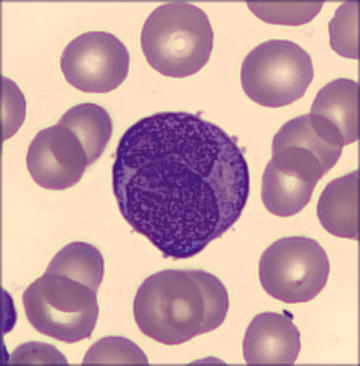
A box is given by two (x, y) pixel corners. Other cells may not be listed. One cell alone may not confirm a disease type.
Stained blood film.
(109, 109)-(251, 260): acute promyelocytic leukemia (AML-M3) cell